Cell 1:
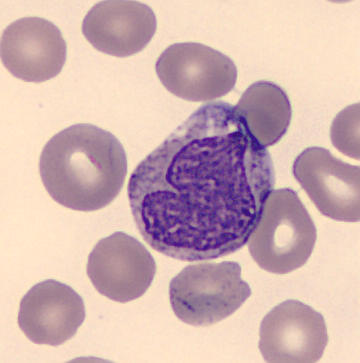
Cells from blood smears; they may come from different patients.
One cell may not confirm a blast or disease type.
Metamyelocyte.
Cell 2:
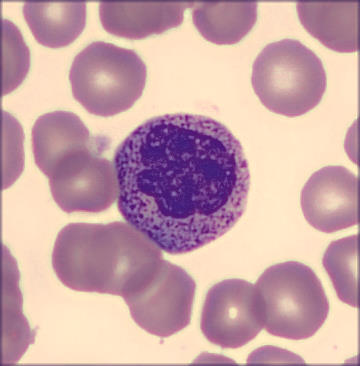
Myelocyte.